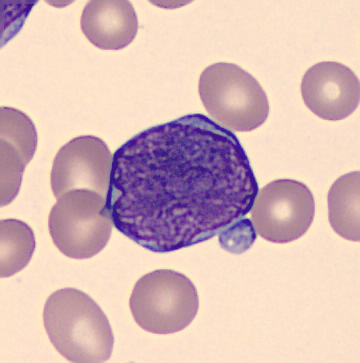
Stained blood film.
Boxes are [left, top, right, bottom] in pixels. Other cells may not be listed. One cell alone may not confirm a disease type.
Lymphoblast: [105, 113, 258, 255]